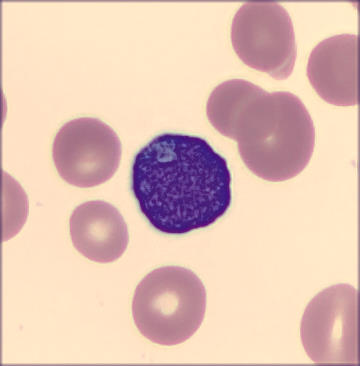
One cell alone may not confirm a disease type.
Peripheral blood smear.
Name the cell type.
This is a lymphoblast.